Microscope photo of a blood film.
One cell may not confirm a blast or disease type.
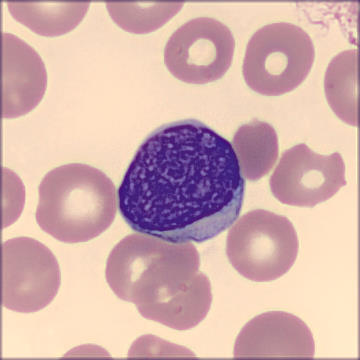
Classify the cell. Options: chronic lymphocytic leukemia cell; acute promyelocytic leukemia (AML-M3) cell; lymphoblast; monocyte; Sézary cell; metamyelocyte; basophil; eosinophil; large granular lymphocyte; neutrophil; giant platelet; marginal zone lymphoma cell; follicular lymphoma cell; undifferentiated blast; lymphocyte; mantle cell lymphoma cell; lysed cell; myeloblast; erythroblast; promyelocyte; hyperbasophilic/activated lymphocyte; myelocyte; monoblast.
Undifferentiated blast.